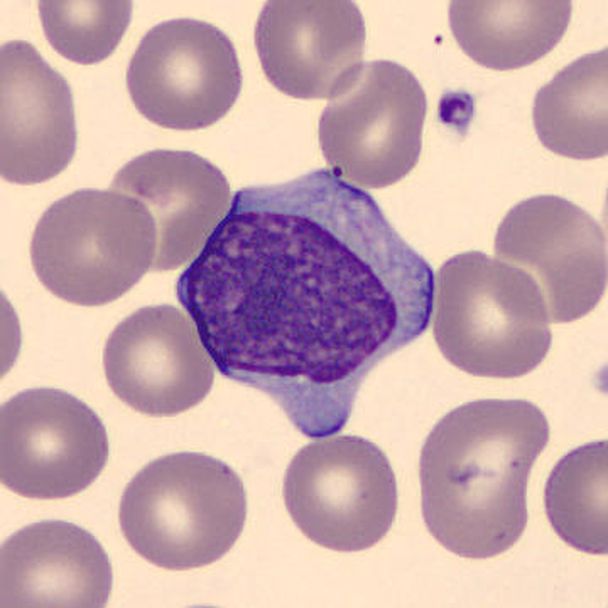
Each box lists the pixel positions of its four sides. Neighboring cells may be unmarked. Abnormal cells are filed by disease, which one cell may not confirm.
Microscope photo of a blood film.
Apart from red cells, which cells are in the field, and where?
Hyperbasophilic/activated lymphocyte: left=180, top=170, right=439, bottom=439